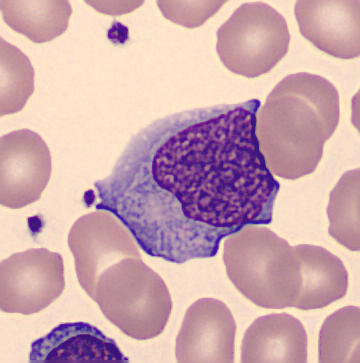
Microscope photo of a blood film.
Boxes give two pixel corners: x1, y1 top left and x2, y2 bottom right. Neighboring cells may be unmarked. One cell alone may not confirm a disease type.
x1=96 y1=100 x2=280 y2=264: hyperbasophilic/activated lymphocyte